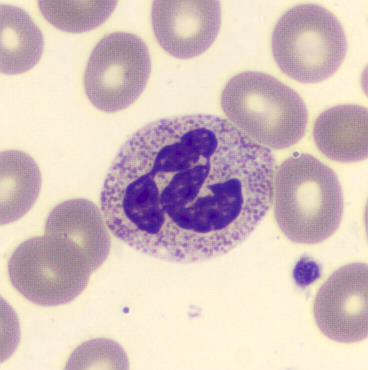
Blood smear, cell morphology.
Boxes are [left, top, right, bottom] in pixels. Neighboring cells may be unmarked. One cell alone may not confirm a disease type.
Neutrophil: [97, 109, 275, 266]